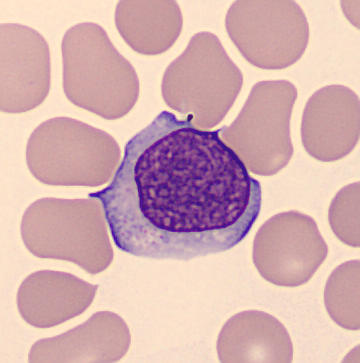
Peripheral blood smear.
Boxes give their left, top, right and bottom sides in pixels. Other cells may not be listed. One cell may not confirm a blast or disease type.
left=99, top=109, right=261, bottom=263: hyperbasophilic/activated lymphocyte